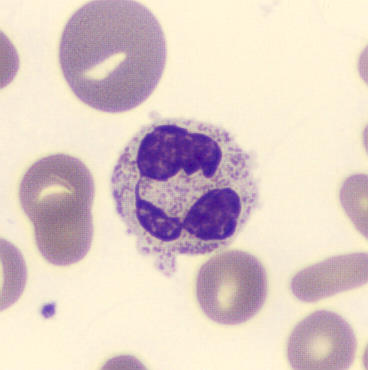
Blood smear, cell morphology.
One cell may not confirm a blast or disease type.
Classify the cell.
This is a neutrophil.